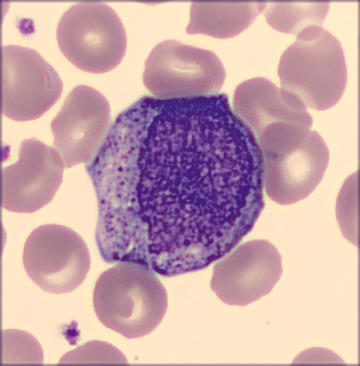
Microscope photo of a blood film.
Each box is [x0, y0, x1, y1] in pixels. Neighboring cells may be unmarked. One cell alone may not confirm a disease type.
Myelocyte: [86, 93, 263, 278]